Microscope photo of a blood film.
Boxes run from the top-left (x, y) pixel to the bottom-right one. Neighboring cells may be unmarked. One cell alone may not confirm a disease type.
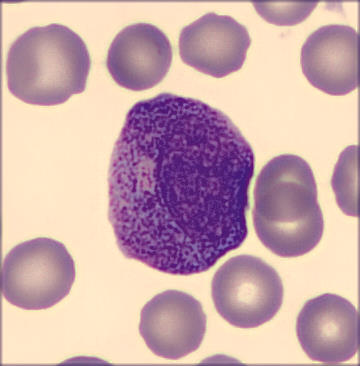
Promyelocyte: (104, 93) to (255, 276)